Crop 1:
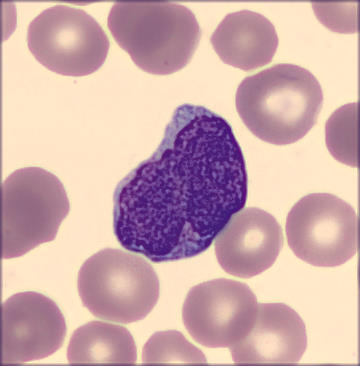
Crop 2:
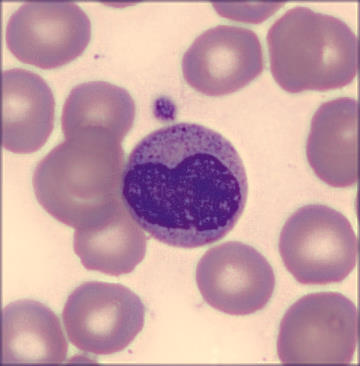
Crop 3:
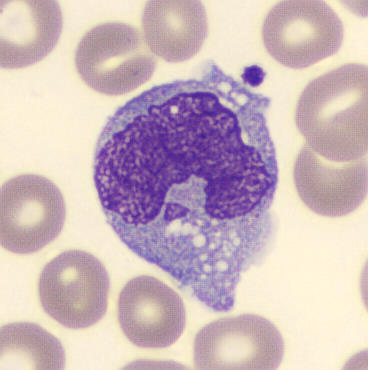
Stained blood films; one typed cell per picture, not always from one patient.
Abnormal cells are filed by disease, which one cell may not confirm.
Crop 1: acute promyelocytic leukemia (AML-M3) cell
Crop 2: metamyelocyte
Crop 3: monocyte